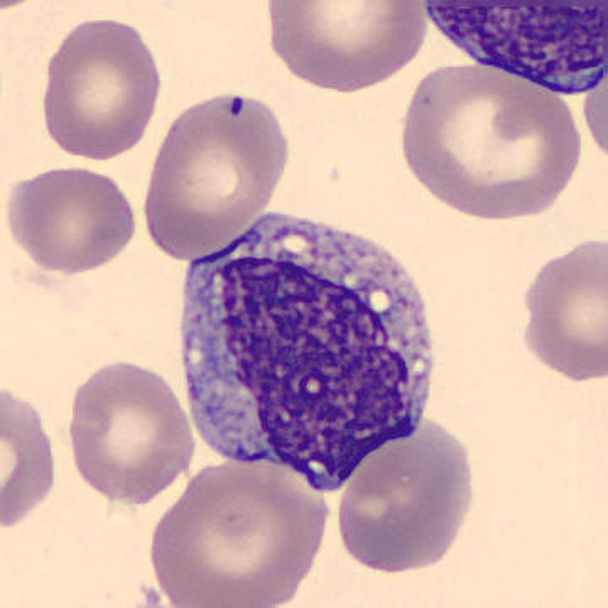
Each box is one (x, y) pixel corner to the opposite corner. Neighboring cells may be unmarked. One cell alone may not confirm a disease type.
Microscope photo of a blood film.
Monocyte: (176, 208) to (437, 494)